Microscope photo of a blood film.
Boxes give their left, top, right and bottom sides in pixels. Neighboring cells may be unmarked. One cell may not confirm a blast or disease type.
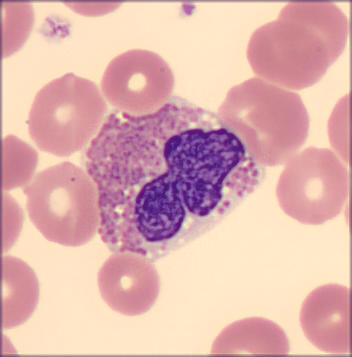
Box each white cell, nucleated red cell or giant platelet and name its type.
Eosinophil: left=86, top=93, right=259, bottom=262